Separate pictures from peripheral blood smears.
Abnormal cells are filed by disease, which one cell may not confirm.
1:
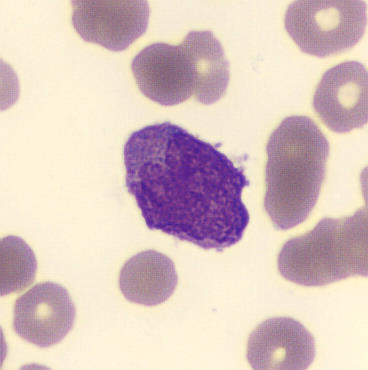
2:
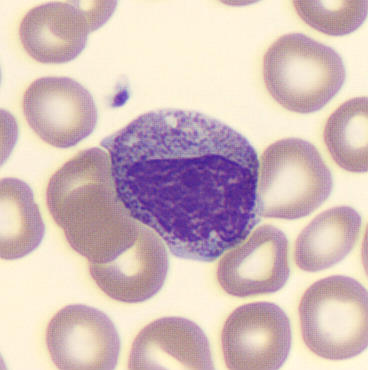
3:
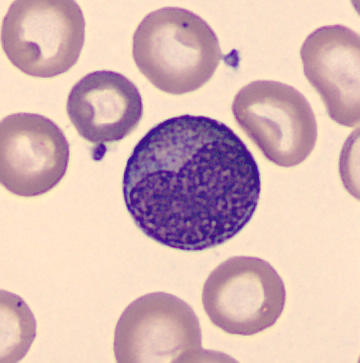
1: acute promyelocytic leukemia (AML-M3) cell
2: metamyelocyte
3: hyperbasophilic/activated lymphocyte